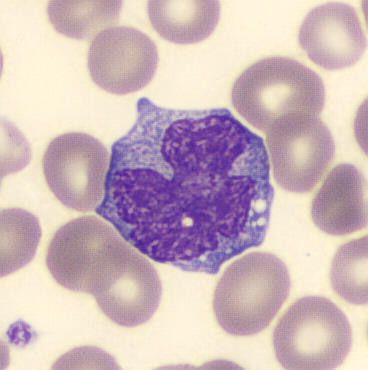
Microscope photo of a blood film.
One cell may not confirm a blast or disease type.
Monocyte.